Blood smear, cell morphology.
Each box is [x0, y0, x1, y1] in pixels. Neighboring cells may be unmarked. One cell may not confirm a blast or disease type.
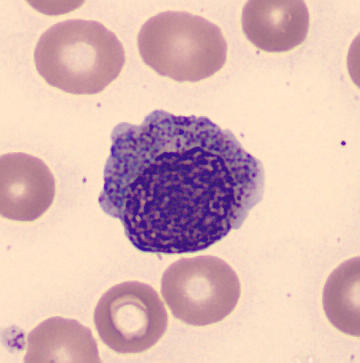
Promyelocyte: [96, 109, 265, 256]